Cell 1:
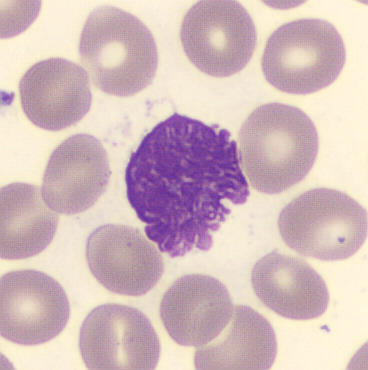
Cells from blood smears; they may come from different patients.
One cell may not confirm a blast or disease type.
Lysed cell.
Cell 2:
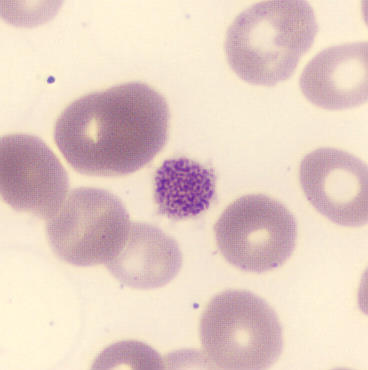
Giant platelet.
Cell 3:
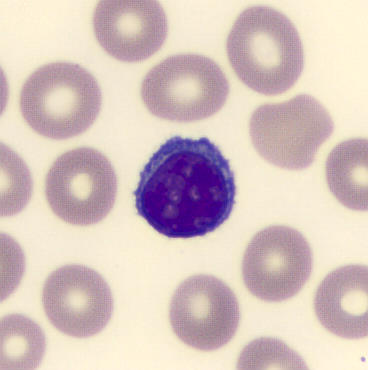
Lymphocyte.